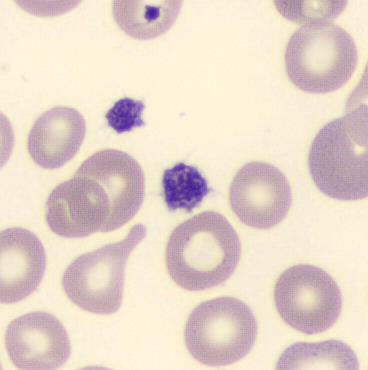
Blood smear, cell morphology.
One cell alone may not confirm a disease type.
Giant platelet.